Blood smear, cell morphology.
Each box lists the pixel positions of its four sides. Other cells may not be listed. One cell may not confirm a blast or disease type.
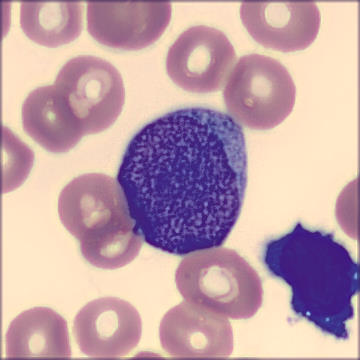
left=115, top=104, right=252, bottom=255: myeloblast
left=264, top=219, right=349, bottom=345: lymphocyte